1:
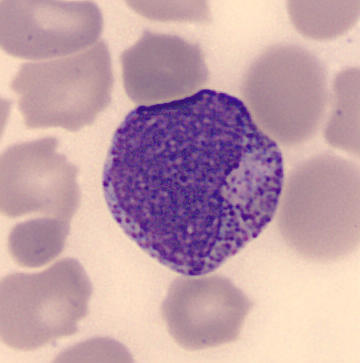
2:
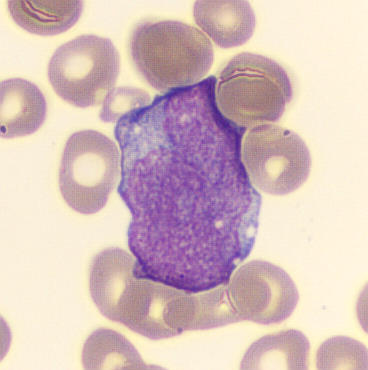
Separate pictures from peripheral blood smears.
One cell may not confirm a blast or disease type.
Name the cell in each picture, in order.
1: promyelocyte
2: acute promyelocytic leukemia (AML-M3) cell